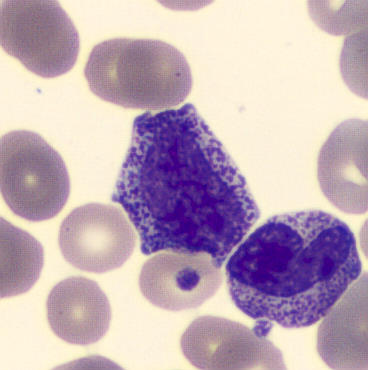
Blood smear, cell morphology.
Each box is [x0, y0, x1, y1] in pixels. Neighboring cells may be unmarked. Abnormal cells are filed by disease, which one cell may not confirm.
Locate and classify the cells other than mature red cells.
Promyelocyte: [111, 101, 258, 264]
Monocyte: [224, 208, 361, 330]